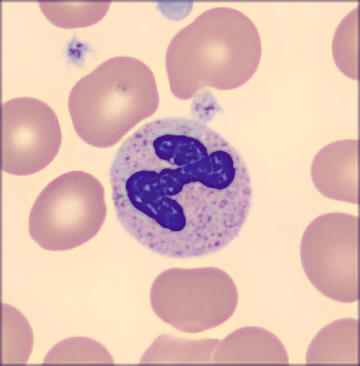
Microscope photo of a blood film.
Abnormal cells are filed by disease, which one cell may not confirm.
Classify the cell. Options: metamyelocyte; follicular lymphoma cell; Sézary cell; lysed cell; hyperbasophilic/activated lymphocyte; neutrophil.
Neutrophil.